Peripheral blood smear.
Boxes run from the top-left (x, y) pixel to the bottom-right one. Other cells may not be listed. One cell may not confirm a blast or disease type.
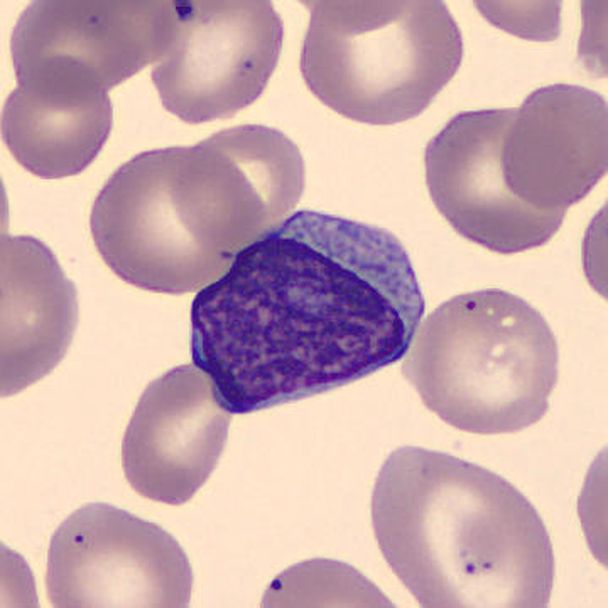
Myeloblast: (190, 205) to (427, 415)